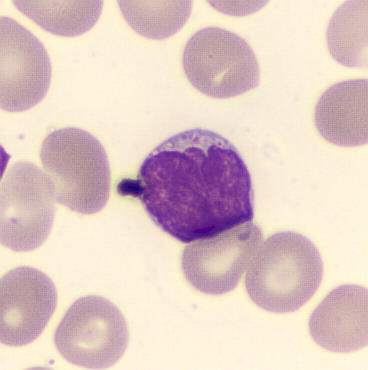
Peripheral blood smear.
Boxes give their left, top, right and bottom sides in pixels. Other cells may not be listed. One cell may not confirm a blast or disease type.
Mantle cell lymphoma cell: left=137, top=125, right=256, bottom=243